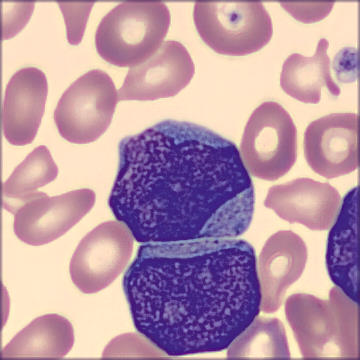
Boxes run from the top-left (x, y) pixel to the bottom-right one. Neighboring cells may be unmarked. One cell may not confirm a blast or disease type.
Stained blood film.
Undifferentiated blast: (106, 117) to (256, 255)
Undifferentiated blast: (121, 237) to (261, 356)
Undifferentiated blast: (324, 181) to (359, 320)
3 cells are marked: undifferentiated blast (3).